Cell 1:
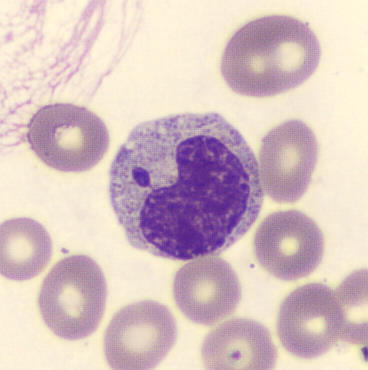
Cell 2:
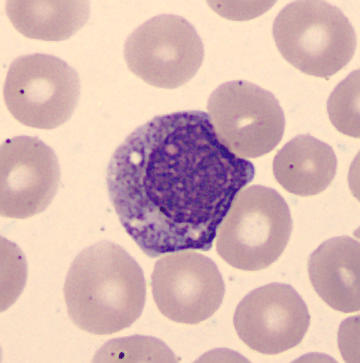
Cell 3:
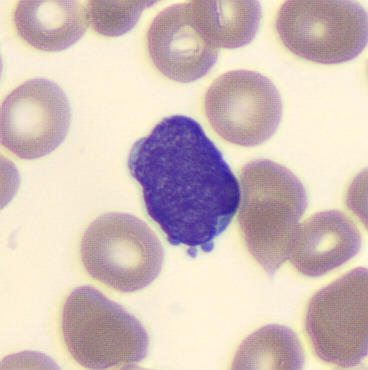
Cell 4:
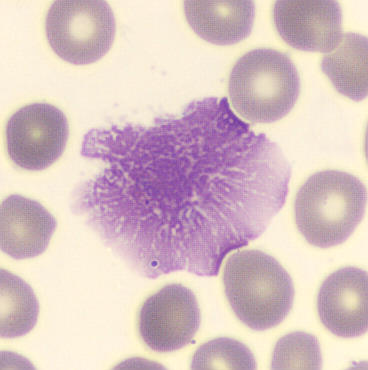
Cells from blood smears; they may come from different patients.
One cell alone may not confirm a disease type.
Cell 1: metamyelocyte
Cell 2: myelocyte
Cell 3: undifferentiated blast
Cell 4: lysed cell